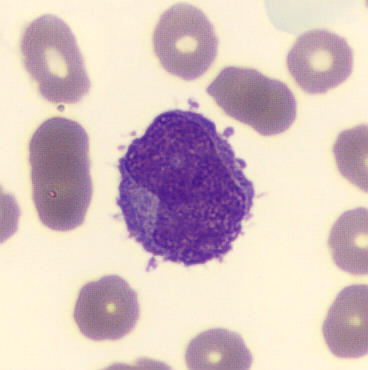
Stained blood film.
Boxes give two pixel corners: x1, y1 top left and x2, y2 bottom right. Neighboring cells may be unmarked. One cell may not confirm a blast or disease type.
Acute promyelocytic leukemia (AML-M3) cell: x1=113 y1=108 x2=256 y2=268